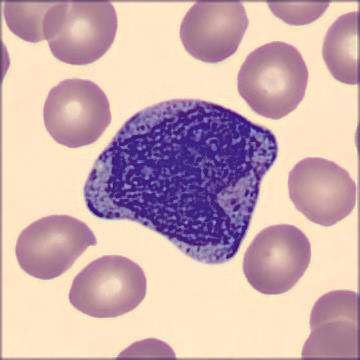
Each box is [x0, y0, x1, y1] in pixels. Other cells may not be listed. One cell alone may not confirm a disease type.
Blood smear, cell morphology.
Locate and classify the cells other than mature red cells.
Acute promyelocytic leukemia (AML-M3) cell: [82, 95, 280, 266]